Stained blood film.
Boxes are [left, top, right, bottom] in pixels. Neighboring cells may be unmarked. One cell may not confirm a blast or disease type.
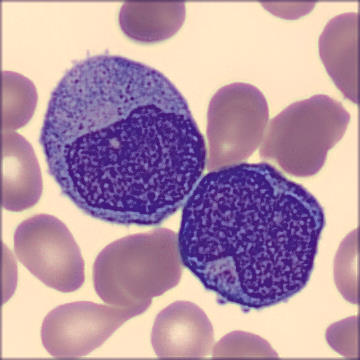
Acute promyelocytic leukemia (AML-M3) cell: [37, 52, 206, 228]
Acute promyelocytic leukemia (AML-M3) cell: [177, 161, 326, 312]